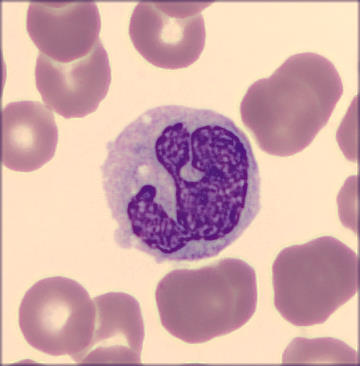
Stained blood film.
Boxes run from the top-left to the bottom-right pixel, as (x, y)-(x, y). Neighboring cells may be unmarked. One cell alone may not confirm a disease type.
Monocyte: (100, 103)-(261, 264)